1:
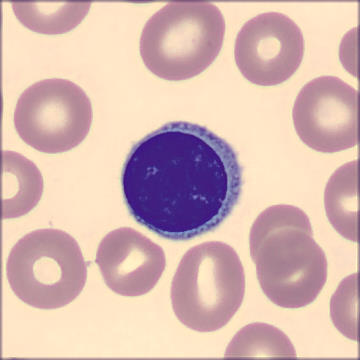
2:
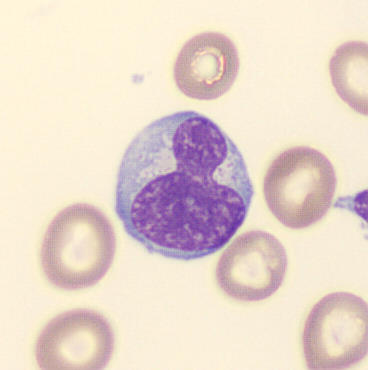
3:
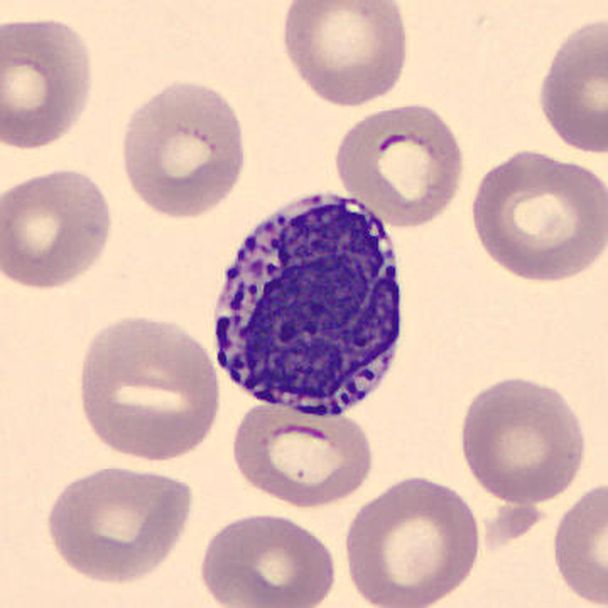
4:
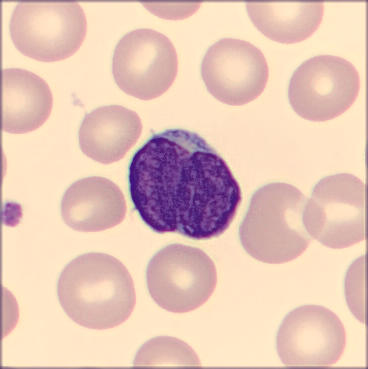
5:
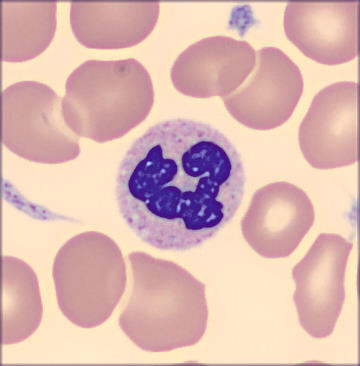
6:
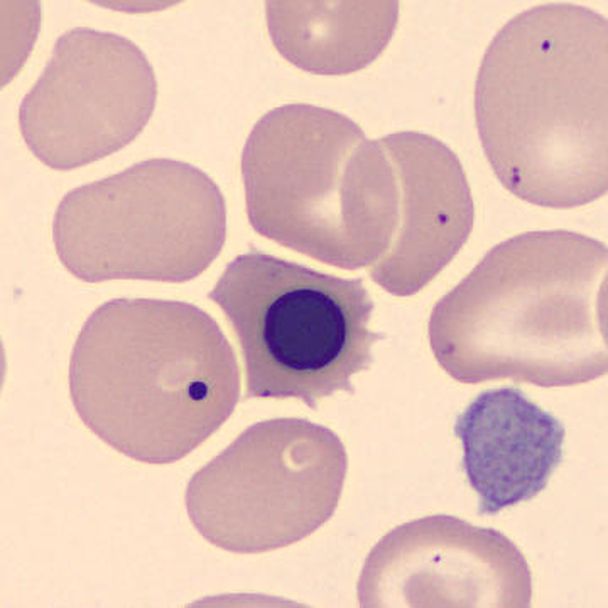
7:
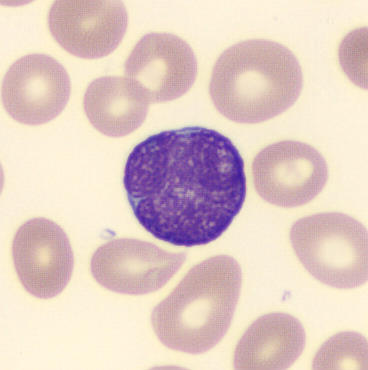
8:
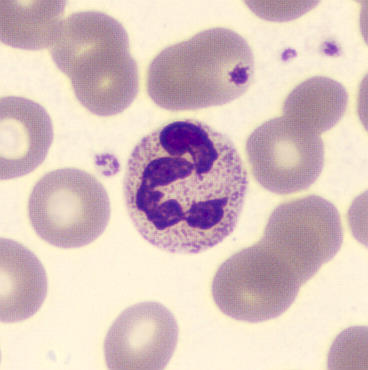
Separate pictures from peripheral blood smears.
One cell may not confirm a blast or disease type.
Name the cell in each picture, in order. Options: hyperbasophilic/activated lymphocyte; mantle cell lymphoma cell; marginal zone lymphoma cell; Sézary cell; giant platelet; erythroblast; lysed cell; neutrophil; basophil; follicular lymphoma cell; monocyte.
1: Sézary cell
2: hyperbasophilic/activated lymphocyte
3: basophil
4: Sézary cell
5: neutrophil
6: erythroblast
7: mantle cell lymphoma cell
8: neutrophil